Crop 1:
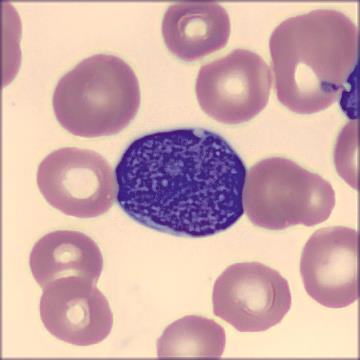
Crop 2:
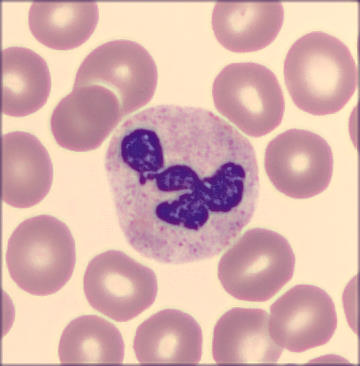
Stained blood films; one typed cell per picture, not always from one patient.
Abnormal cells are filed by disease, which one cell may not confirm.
Crop 1: undifferentiated blast
Crop 2: neutrophil